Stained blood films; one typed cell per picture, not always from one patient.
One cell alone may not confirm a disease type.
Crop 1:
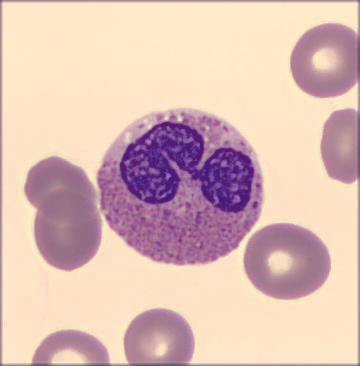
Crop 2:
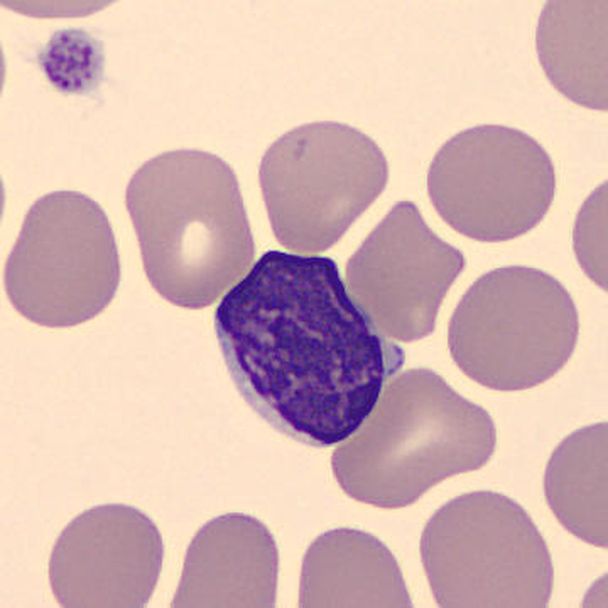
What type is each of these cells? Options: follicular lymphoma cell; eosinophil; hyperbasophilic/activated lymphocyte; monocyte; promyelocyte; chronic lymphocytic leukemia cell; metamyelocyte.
Crop 1: eosinophil
Crop 2: chronic lymphocytic leukemia cell